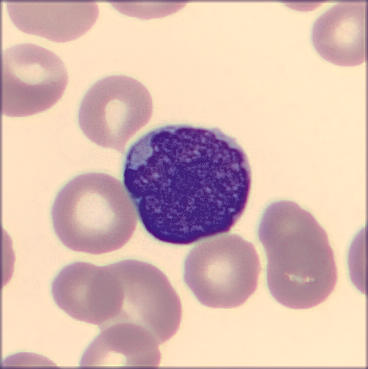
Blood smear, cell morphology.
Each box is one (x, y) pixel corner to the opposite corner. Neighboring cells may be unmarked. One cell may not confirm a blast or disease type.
Lymphoblast: (122, 121) to (252, 246)